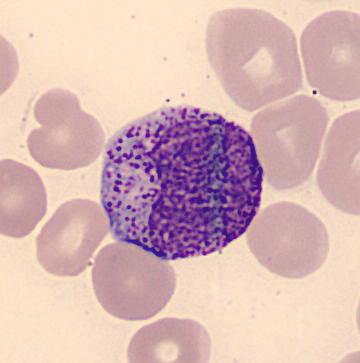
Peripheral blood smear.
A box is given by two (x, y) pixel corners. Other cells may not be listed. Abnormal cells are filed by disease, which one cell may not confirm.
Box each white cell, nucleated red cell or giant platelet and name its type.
Promyelocyte: (99, 104)-(265, 262)